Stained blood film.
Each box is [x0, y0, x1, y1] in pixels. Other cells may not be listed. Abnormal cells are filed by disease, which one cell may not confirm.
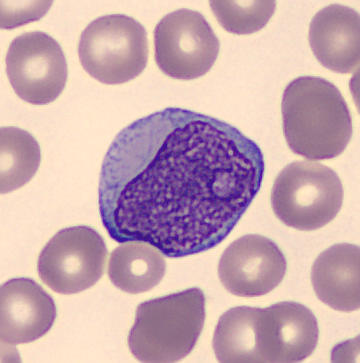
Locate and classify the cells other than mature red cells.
Myeloblast: [94, 105, 266, 258]